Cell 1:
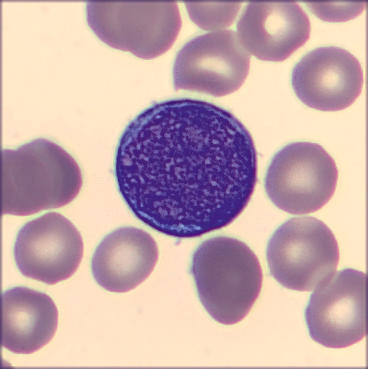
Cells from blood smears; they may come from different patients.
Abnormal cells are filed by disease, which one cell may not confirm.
Lymphoblast.
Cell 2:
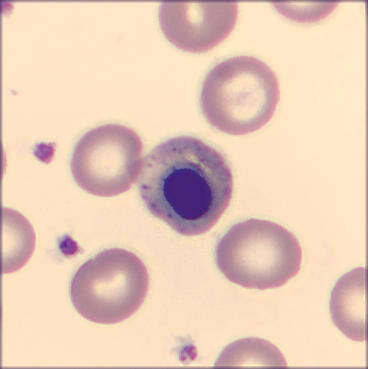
Erythroblast.